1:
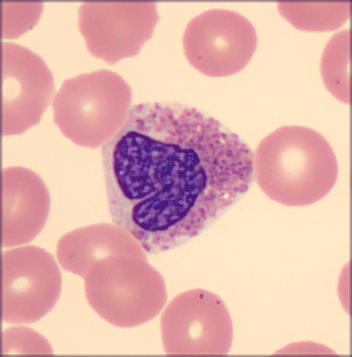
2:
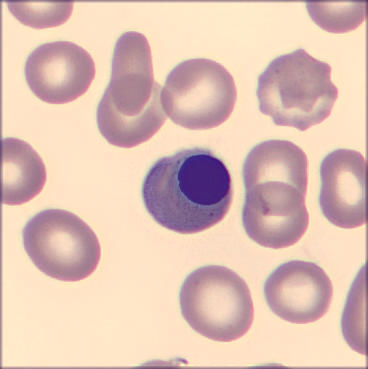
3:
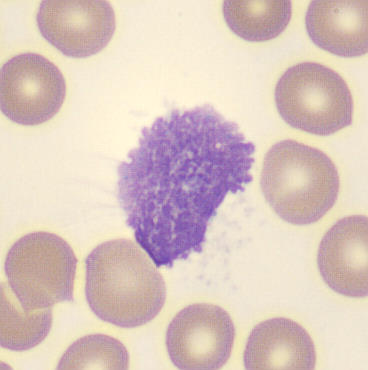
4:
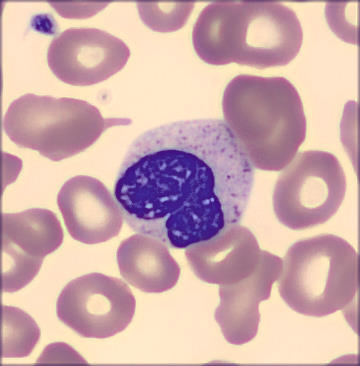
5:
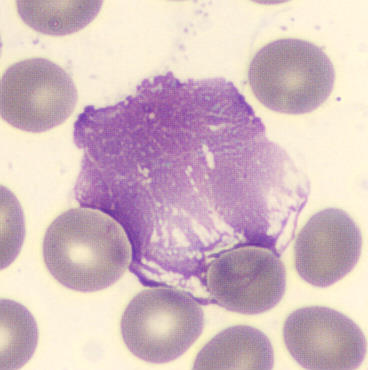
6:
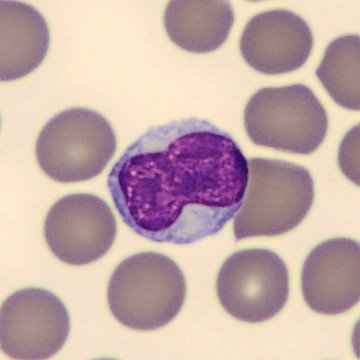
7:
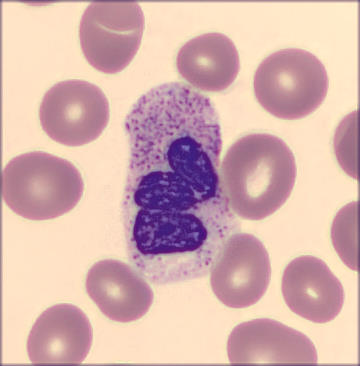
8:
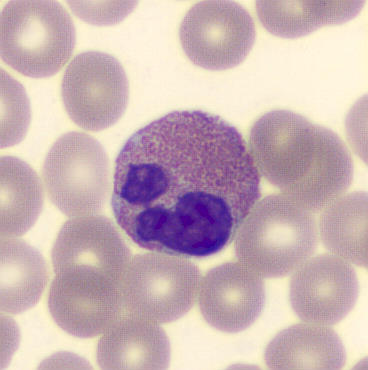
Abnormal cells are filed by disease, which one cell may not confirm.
Cells from blood smears; they may come from different patients.
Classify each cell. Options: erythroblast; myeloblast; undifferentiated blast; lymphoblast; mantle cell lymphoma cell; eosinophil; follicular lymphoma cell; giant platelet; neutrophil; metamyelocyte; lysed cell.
1: eosinophil
2: erythroblast
3: lysed cell
4: metamyelocyte
5: lysed cell
6: follicular lymphoma cell
7: neutrophil
8: eosinophil